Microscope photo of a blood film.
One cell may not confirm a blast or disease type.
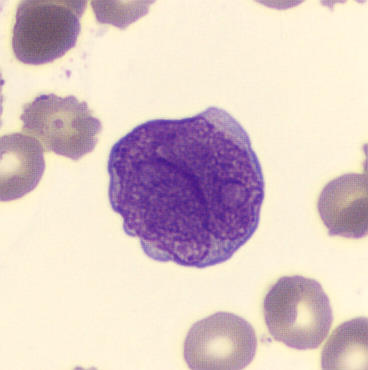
Acute promyelocytic leukemia (AML-M3) cell.